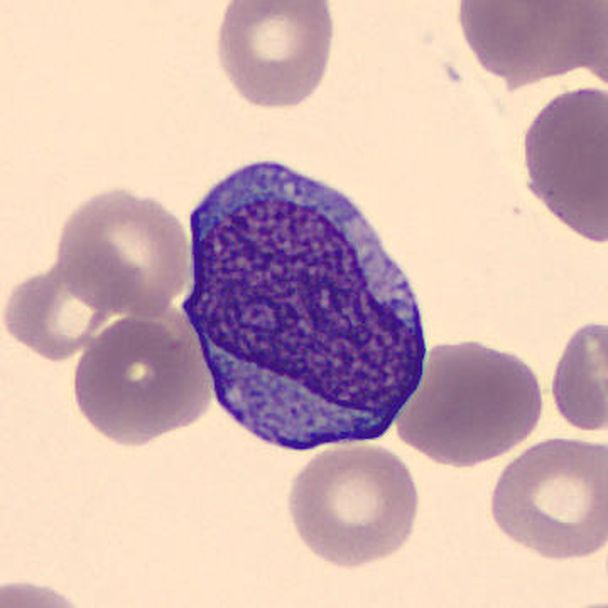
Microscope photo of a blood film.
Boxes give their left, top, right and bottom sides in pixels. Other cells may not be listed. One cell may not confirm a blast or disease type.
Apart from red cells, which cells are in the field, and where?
Myeloblast: left=181, top=162, right=429, bottom=453